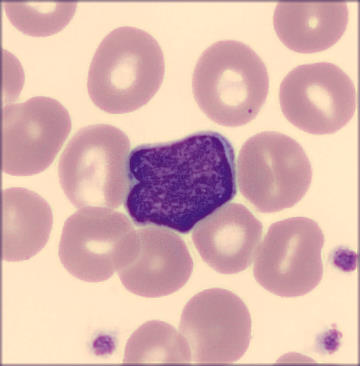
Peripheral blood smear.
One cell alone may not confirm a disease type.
The cell is a follicular lymphoma cell.